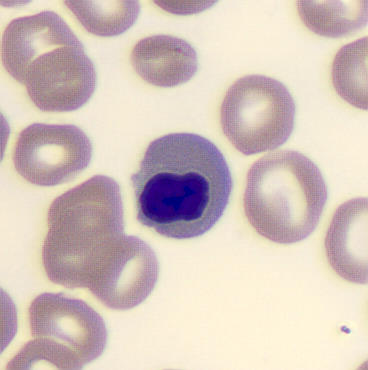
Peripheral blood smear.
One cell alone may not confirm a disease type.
Cell type: erythroblast.